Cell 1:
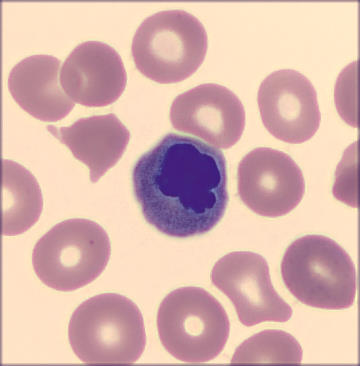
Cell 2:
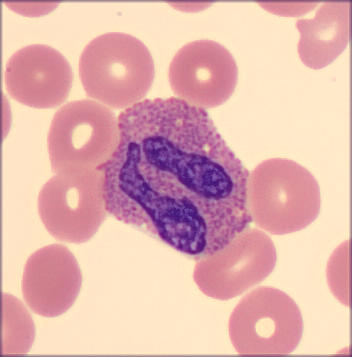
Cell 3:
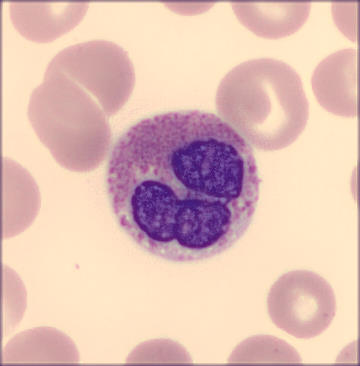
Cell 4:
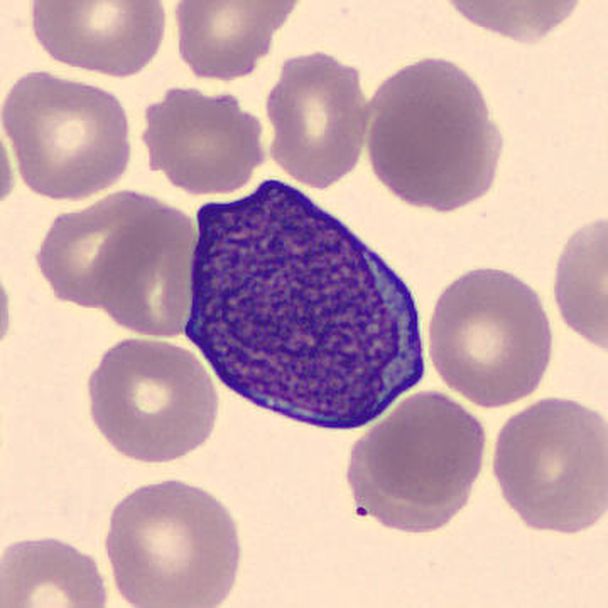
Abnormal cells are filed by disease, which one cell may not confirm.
Stained blood films; one typed cell per picture, not always from one patient.
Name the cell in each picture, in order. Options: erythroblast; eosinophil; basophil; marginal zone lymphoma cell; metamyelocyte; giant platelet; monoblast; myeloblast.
Cell 1: erythroblast
Cell 2: eosinophil
Cell 3: eosinophil
Cell 4: myeloblast